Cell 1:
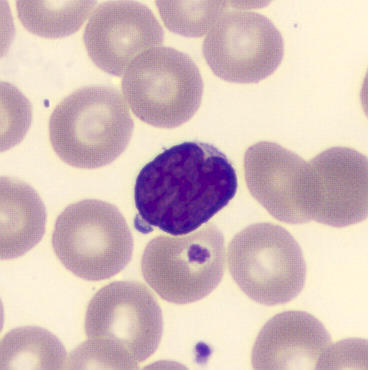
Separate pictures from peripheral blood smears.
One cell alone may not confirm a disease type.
Follicular lymphoma cell.
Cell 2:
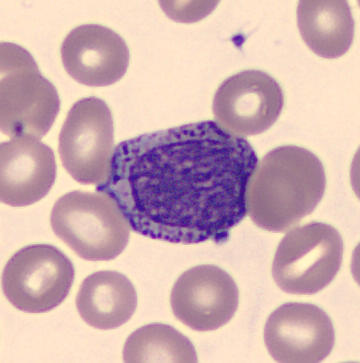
Myelocyte.
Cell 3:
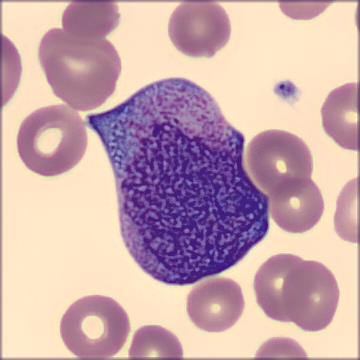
Acute promyelocytic leukemia (AML-M3) cell.
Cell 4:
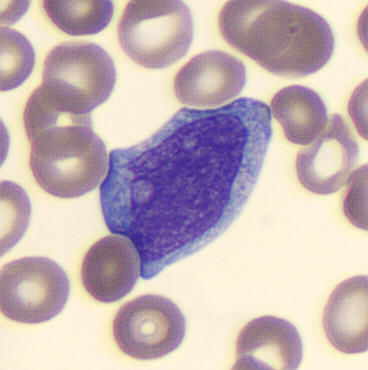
Myeloblast.
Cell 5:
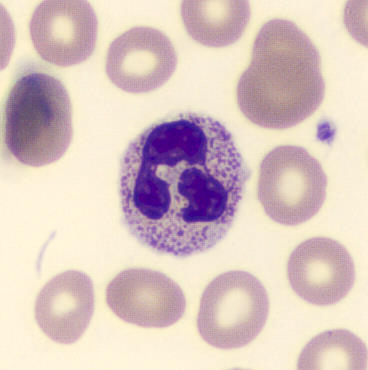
Neutrophil.
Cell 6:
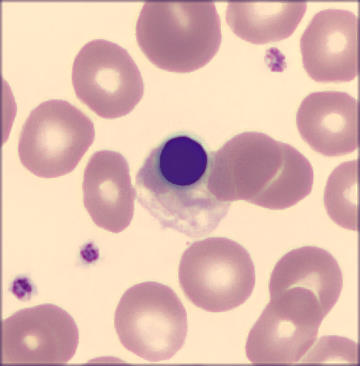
Erythroblast.